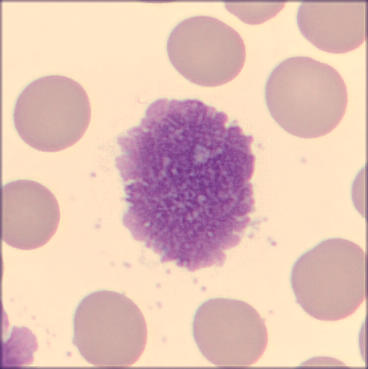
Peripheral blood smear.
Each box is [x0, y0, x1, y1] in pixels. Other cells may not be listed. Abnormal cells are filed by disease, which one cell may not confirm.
Lysed cell: [115, 99, 257, 270]